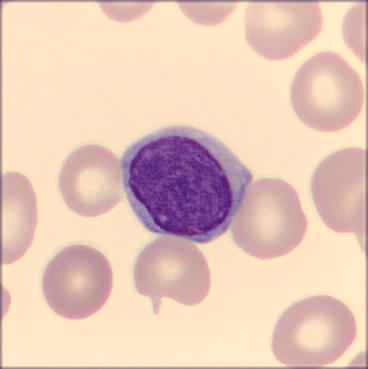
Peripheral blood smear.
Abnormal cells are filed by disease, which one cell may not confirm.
Lymphocyte.